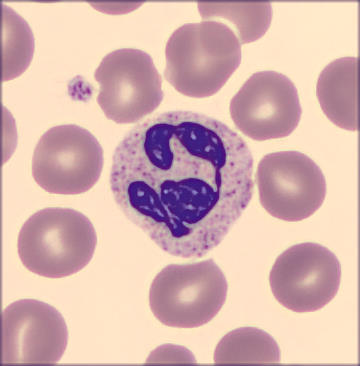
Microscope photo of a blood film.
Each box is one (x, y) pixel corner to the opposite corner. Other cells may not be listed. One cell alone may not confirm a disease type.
(109, 107) to (253, 260): neutrophil